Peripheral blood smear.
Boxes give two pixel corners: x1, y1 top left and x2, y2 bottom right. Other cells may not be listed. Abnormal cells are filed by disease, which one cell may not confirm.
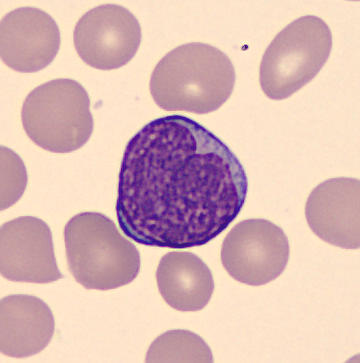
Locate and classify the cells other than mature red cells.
Lymphoblast: x1=112 y1=114 x2=249 y2=251